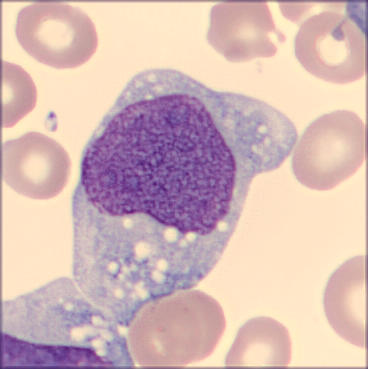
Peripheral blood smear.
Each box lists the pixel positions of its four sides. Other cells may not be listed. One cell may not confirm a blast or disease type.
Monoblast: left=72, top=59, right=285, bottom=326